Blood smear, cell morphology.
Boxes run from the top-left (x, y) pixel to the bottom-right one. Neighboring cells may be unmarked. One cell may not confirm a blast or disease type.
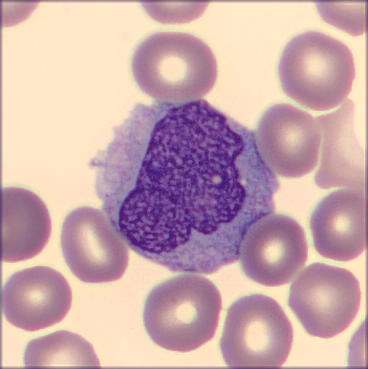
(89, 94) to (278, 278): monocyte